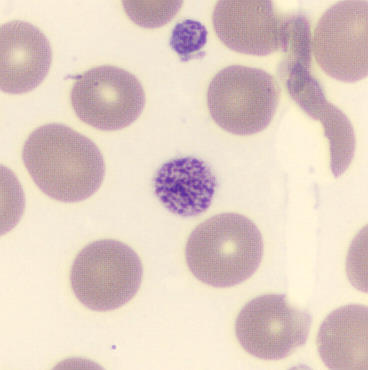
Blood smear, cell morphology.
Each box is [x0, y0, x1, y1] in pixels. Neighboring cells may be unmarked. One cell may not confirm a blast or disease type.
[141, 140, 221, 215]: giant platelet